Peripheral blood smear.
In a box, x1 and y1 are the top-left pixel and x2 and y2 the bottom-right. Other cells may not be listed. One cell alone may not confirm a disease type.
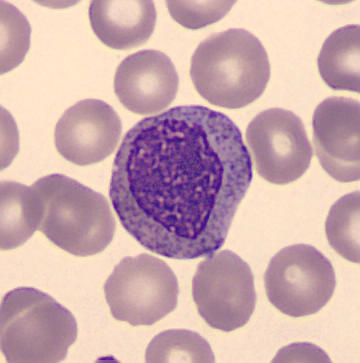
Myelocyte: x1=108 y1=105 x2=253 y2=260